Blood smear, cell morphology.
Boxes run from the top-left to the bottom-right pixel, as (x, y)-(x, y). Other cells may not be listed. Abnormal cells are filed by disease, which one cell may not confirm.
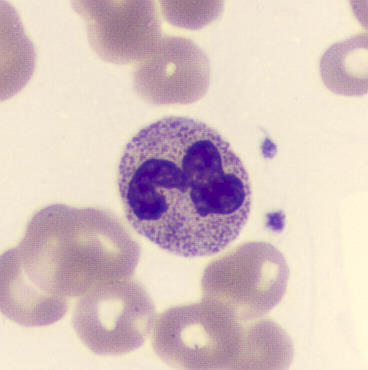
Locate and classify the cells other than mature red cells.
Neutrophil: (115, 114)-(254, 260)